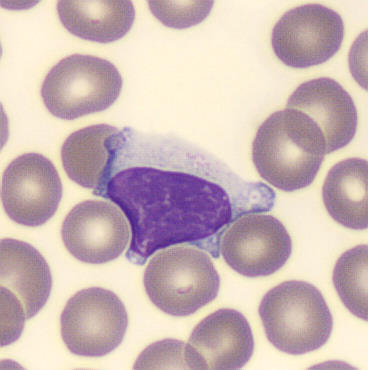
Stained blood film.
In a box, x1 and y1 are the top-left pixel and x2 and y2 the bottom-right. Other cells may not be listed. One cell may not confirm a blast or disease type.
Large granular lymphocyte: x1=97 y1=126 x2=243 y2=264